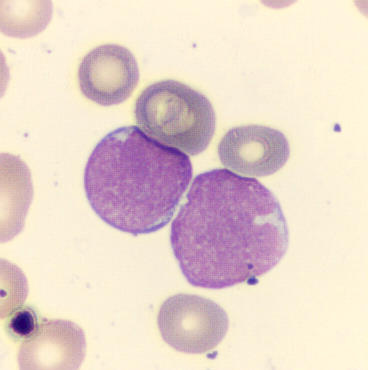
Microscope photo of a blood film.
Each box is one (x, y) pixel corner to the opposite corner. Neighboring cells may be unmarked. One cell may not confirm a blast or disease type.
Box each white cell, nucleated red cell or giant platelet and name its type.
Lymphoblast: (81, 123) to (193, 237)
Lymphoblast: (170, 167) to (288, 290)